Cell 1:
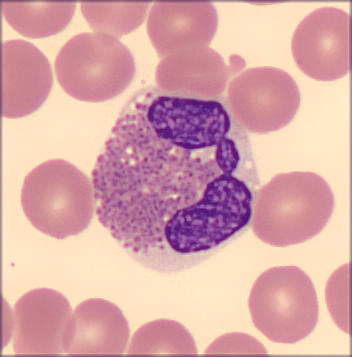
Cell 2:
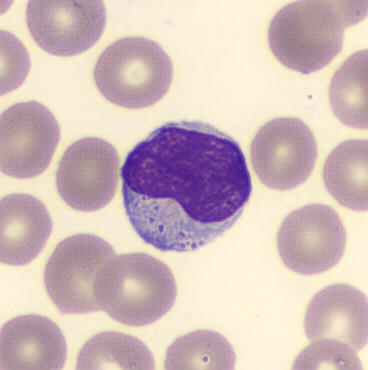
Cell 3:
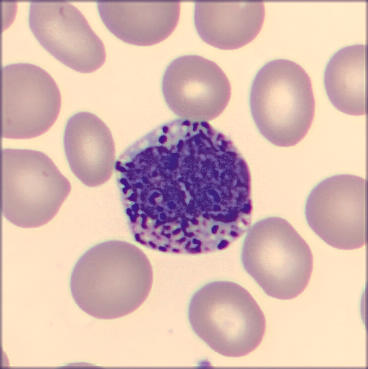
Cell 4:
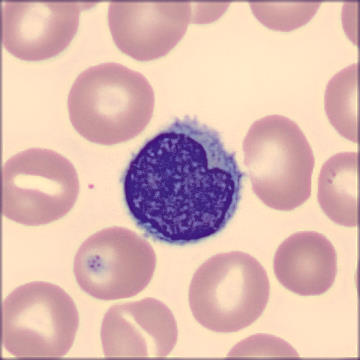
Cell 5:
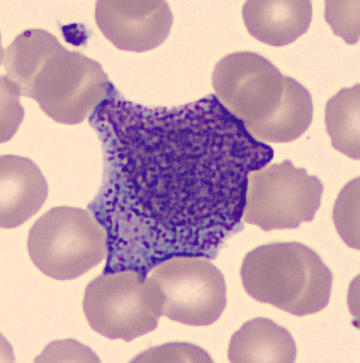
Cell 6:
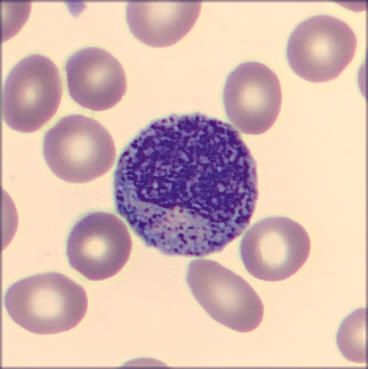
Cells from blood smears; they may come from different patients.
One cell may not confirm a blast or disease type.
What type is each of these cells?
Cell 1: eosinophil
Cell 2: large granular lymphocyte
Cell 3: basophil
Cell 4: Sézary cell
Cell 5: promyelocyte
Cell 6: myelocyte